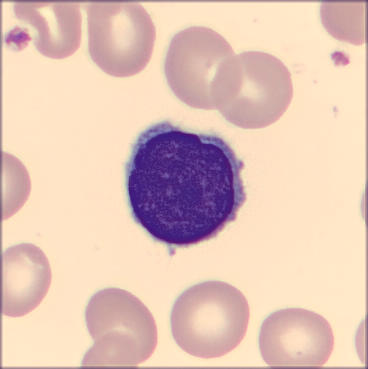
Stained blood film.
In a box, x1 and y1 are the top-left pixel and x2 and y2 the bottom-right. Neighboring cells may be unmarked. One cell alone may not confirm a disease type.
x1=123 y1=120 x2=246 y2=246: Sézary cell